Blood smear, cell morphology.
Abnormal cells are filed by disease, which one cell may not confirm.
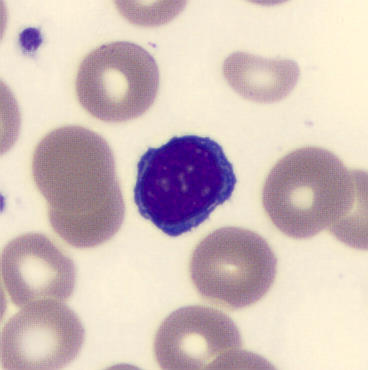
The cell is a lymphocyte.